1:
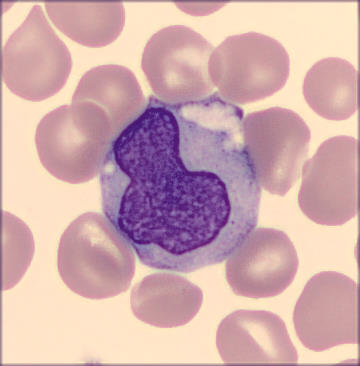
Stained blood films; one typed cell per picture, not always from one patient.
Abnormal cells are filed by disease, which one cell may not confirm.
Monocyte.
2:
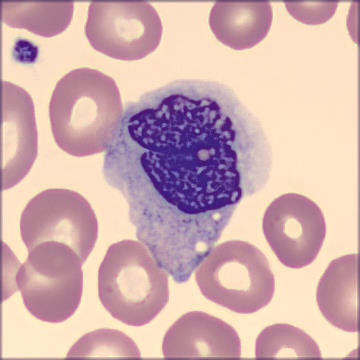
Monocyte.
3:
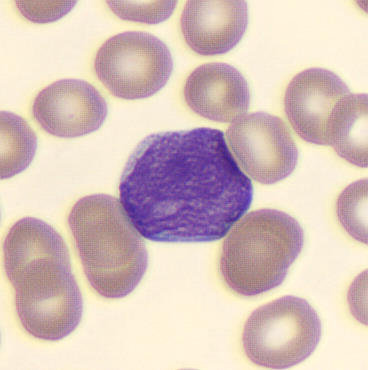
Lymphoblast.
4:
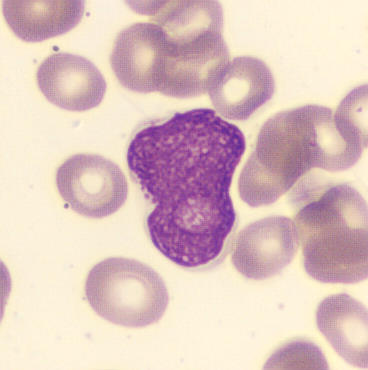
Lysed cell.
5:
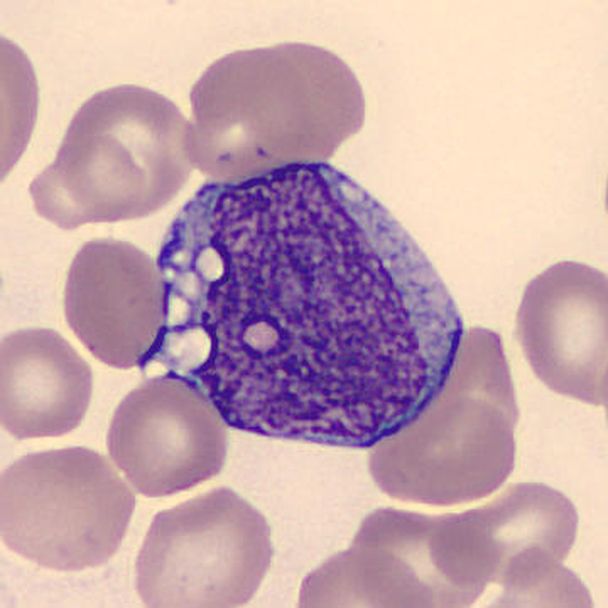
Myeloblast.
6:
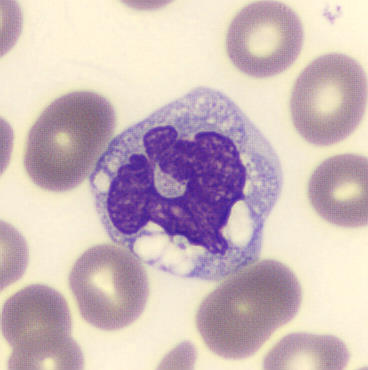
Monocyte.